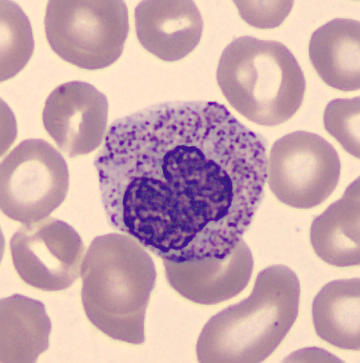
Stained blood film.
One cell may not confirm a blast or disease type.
Metamyelocyte.